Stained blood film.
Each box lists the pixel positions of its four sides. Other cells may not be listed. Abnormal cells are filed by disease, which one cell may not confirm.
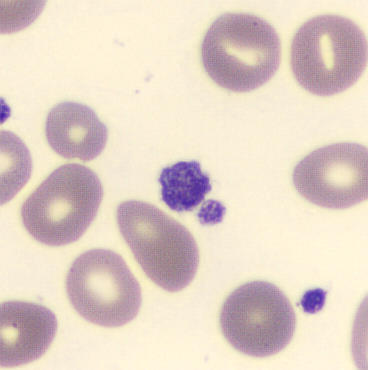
Giant platelet: left=145, top=152, right=201, bottom=205